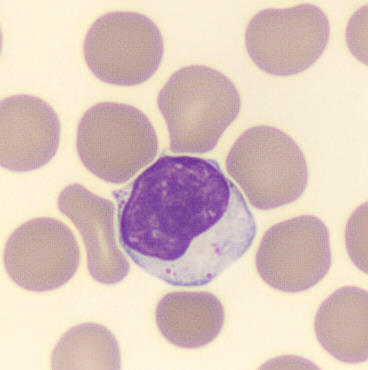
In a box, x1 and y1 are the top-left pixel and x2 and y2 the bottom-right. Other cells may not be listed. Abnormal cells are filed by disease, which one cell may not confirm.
Stained blood film.
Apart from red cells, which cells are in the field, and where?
Large granular lymphocyte: x1=115 y1=151 x2=256 y2=289